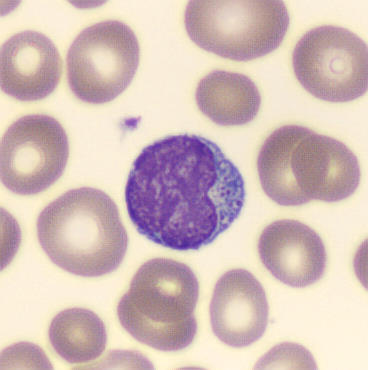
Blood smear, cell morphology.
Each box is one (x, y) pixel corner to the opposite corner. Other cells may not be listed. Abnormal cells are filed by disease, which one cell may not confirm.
Large granular lymphocyte: (122, 129) to (248, 255)